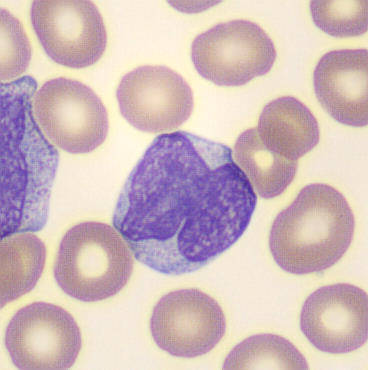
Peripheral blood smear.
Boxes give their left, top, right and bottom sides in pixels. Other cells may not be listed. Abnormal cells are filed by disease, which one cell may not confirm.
Monocyte: left=106, top=123, right=259, bottom=280